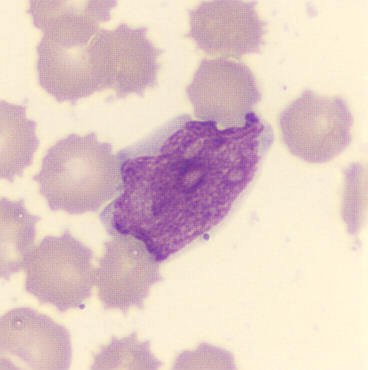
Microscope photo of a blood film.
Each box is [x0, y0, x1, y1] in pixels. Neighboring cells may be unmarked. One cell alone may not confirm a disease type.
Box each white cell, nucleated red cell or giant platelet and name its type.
Undifferentiated blast: [102, 112, 275, 264]